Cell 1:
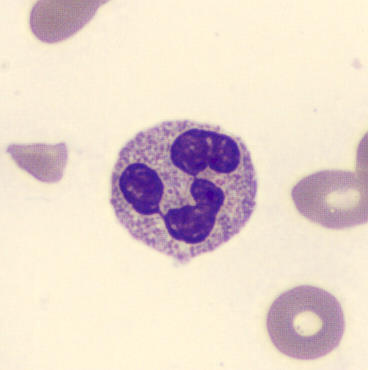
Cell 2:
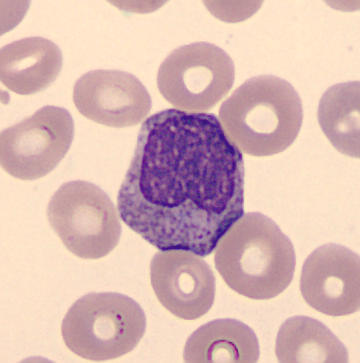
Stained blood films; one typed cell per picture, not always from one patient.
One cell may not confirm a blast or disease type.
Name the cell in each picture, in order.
Cell 1: neutrophil
Cell 2: myelocyte